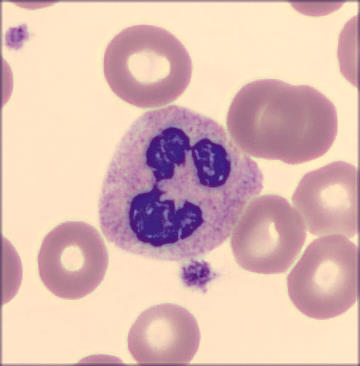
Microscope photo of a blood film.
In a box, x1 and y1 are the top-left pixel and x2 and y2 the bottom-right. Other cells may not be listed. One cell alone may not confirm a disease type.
Neutrophil: x1=96 y1=105 x2=258 y2=263